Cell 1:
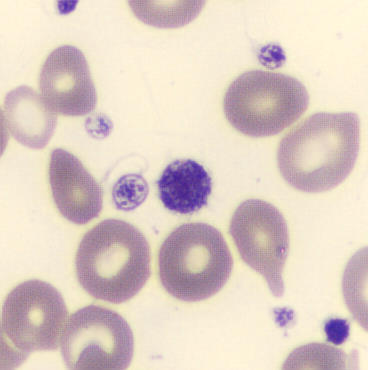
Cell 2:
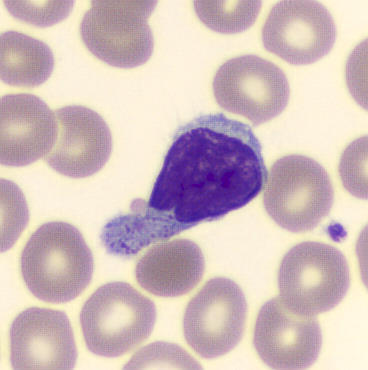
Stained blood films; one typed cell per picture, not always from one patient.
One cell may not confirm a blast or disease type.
Cell 1: giant platelet
Cell 2: large granular lymphocyte